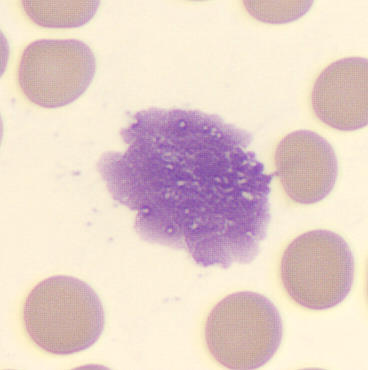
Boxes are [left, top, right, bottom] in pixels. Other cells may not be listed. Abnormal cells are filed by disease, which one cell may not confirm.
Blood smear, cell morphology.
[99, 103, 274, 270]: lysed cell